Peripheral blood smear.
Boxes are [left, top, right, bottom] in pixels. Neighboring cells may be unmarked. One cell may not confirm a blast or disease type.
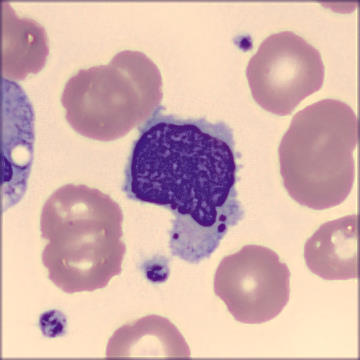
Large granular lymphocyte: [125, 112, 243, 263]